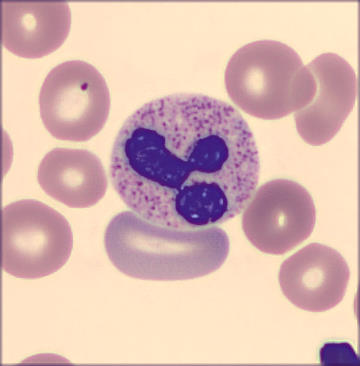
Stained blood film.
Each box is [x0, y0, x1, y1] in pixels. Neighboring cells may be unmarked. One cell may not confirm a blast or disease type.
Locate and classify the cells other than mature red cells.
Neutrophil: [109, 89, 260, 231]